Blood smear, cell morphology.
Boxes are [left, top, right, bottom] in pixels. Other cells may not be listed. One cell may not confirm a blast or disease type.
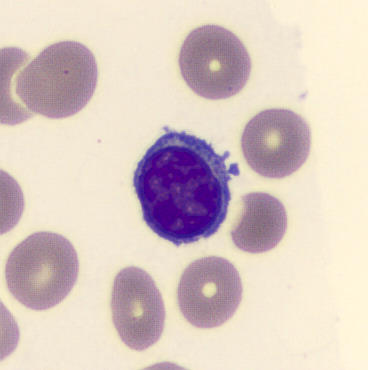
[131, 127, 232, 247]: lymphocyte